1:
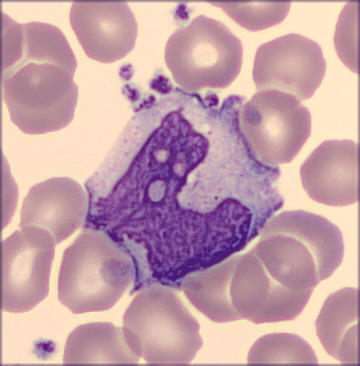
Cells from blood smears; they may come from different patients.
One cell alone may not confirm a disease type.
Monocyte.
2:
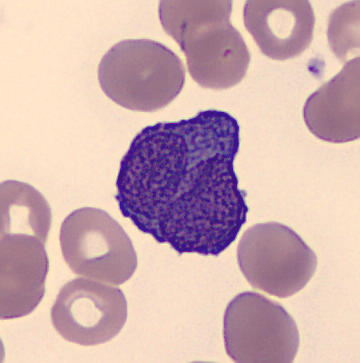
Acute promyelocytic leukemia (AML-M3) cell.
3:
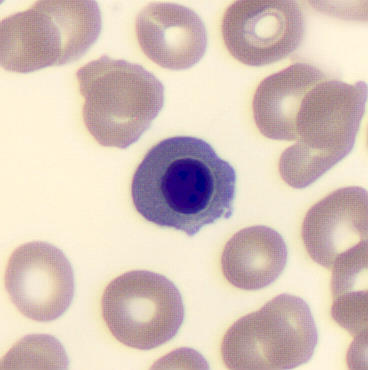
Erythroblast.